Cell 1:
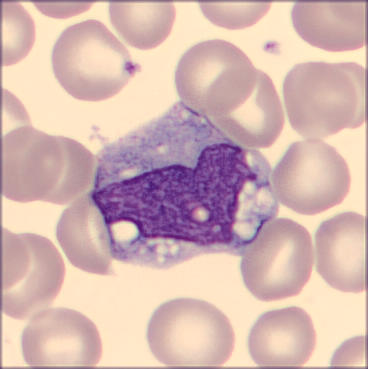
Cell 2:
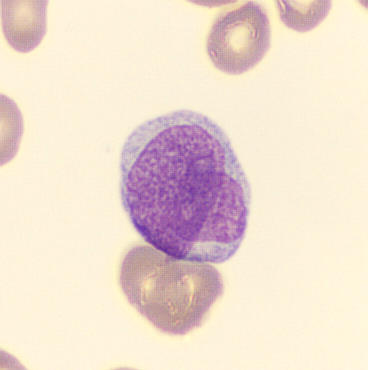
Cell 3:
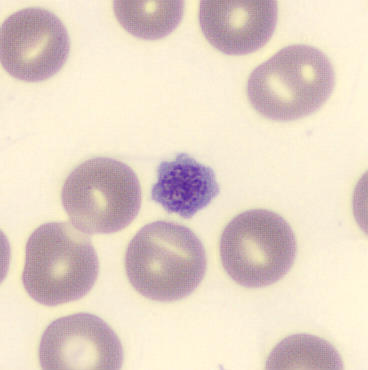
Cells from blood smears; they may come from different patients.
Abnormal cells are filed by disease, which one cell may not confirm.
Cell 1: monocyte
Cell 2: acute promyelocytic leukemia (AML-M3) cell
Cell 3: giant platelet